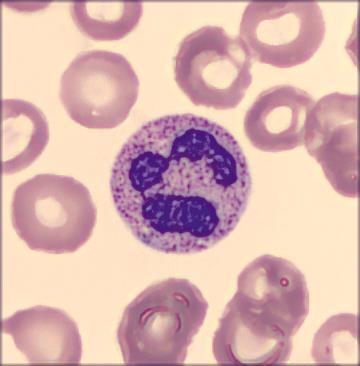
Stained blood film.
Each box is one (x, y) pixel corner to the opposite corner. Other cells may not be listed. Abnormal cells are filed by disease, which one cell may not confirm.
Neutrophil: (108, 112) to (253, 258)